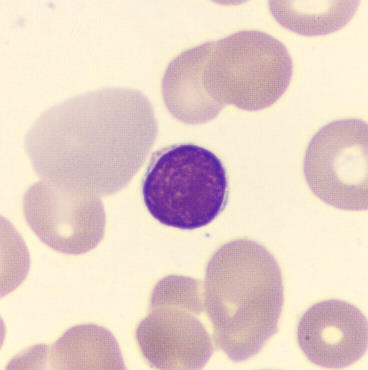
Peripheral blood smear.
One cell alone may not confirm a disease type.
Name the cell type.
The cell is a follicular lymphoma cell.